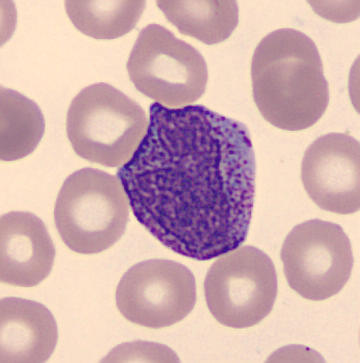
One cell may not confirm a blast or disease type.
Stained blood film.
Promyelocyte.